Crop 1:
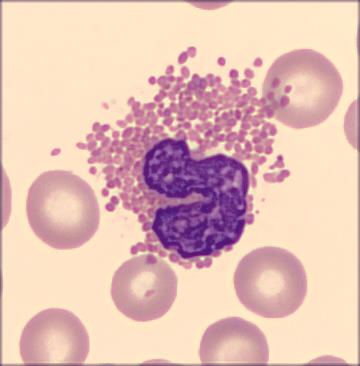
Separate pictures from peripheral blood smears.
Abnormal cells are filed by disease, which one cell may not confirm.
Lysed cell.
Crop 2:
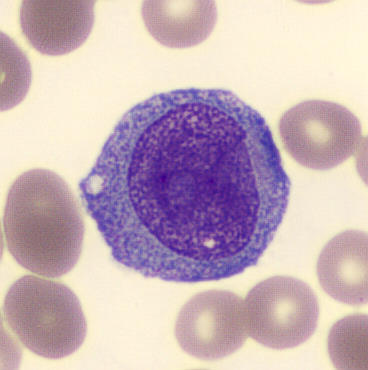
Monoblast.
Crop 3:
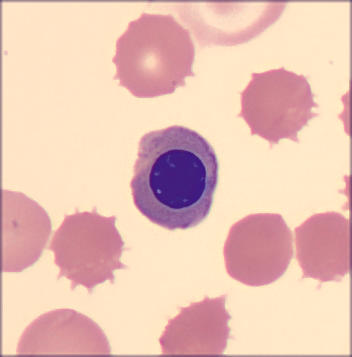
Erythroblast.
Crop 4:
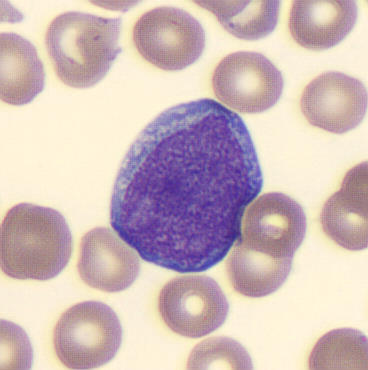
Myeloblast.